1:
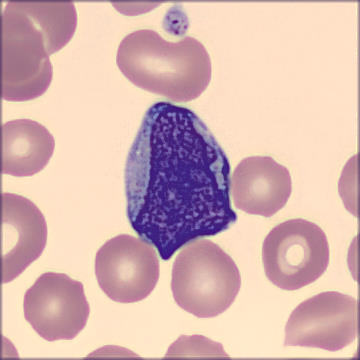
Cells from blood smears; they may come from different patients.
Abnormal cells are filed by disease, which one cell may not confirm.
Lymphoblast.
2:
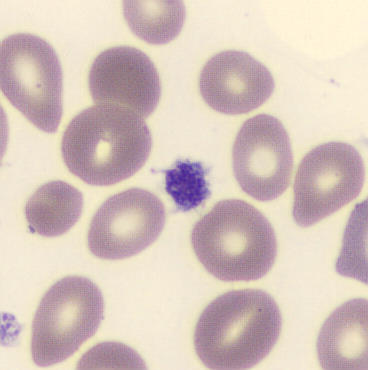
Giant platelet.